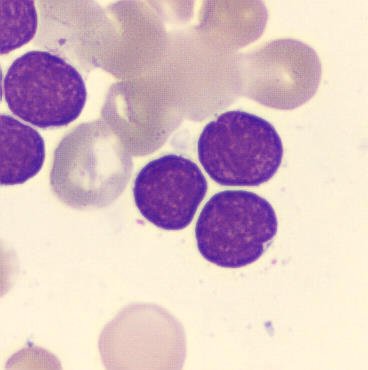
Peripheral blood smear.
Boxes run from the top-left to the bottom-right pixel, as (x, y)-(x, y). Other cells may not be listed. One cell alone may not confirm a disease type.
4 cells are marked: follicular lymphoma cell (4).
(2, 47)-(89, 128): follicular lymphoma cell
(131, 151)-(208, 232): follicular lymphoma cell
(193, 187)-(280, 271): follicular lymphoma cell
(196, 107)-(284, 188): follicular lymphoma cell